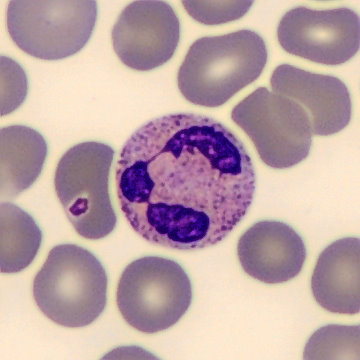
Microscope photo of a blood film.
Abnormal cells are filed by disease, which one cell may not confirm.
This is a neutrophil.